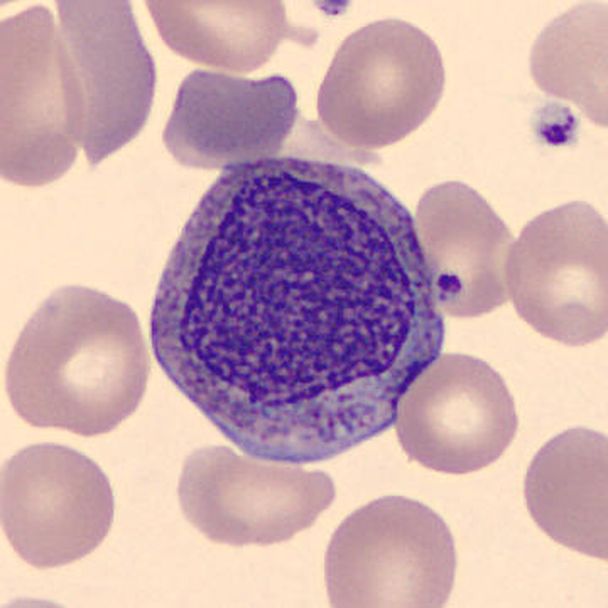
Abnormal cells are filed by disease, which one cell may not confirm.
Microscope photo of a blood film.
Classified as a promyelocyte.